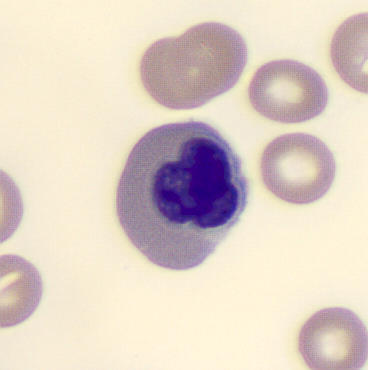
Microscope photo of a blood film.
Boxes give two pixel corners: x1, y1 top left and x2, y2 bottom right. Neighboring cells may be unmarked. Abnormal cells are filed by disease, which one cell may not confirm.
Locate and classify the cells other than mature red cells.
Erythroblast: x1=111 y1=117 x2=252 y2=273